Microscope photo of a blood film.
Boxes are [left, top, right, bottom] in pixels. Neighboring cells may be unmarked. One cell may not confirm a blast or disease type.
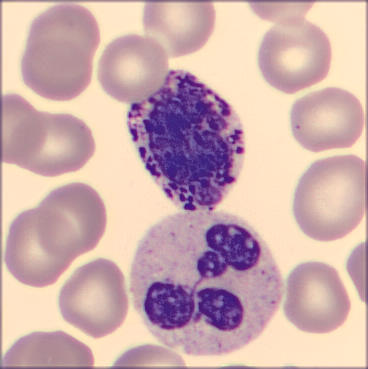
Basophil: [125, 68, 246, 211]
Neutrophil: [128, 208, 284, 359]